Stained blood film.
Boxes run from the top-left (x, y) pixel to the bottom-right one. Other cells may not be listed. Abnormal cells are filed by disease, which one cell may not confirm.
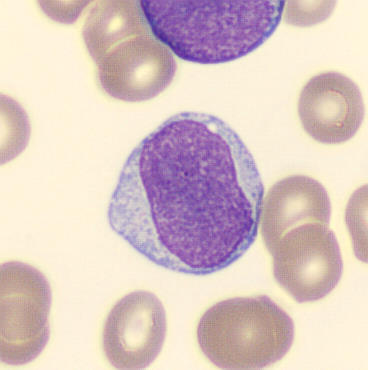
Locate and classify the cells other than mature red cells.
Monoblast: (105, 108) to (267, 277)
Monoblast: (134, 0) to (279, 82)